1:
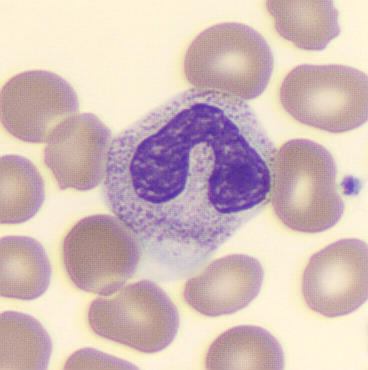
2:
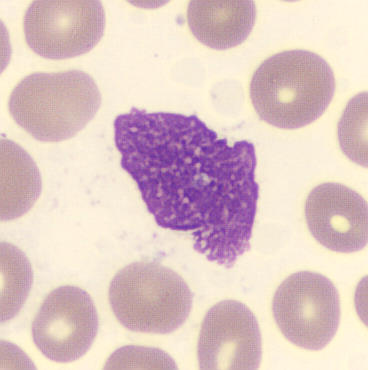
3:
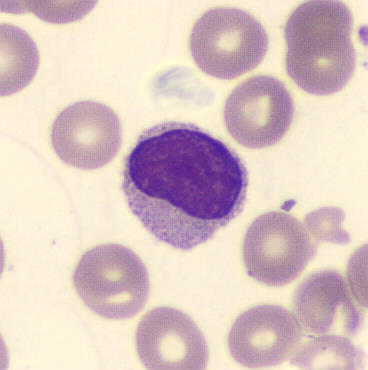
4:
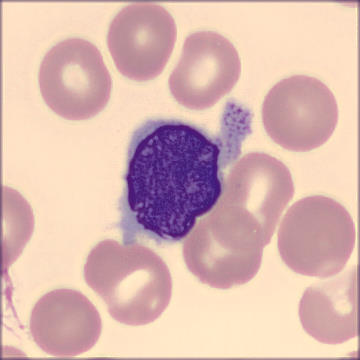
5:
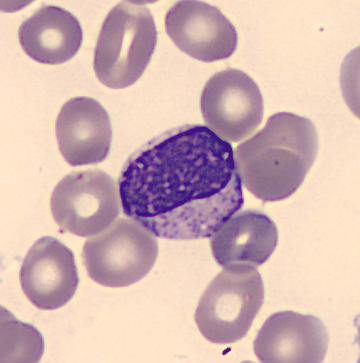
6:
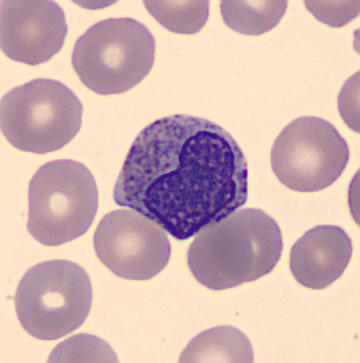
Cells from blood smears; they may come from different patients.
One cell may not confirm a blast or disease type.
1: metamyelocyte
2: lysed cell
3: lymphocyte
4: large granular lymphocyte
5: metamyelocyte
6: metamyelocyte